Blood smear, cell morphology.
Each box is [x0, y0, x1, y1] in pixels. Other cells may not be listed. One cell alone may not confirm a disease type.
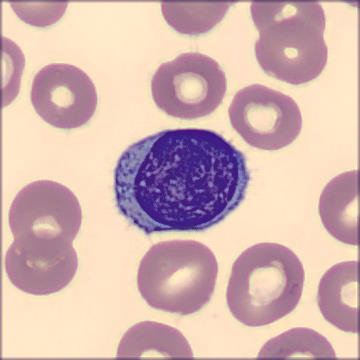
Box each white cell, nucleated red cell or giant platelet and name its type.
Lymphocyte: [112, 126, 252, 236]